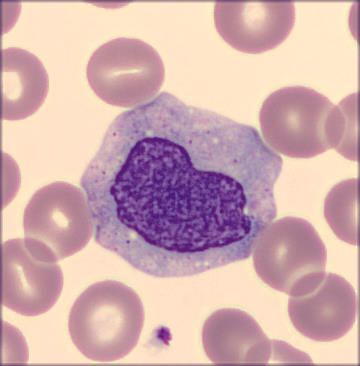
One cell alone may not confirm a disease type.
Stained blood film.
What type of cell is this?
Monocyte.